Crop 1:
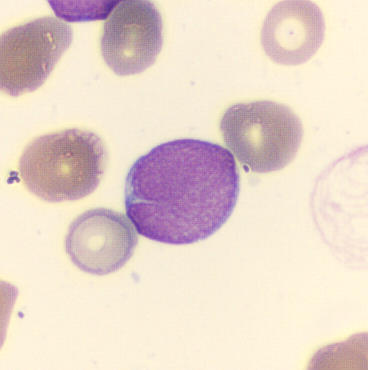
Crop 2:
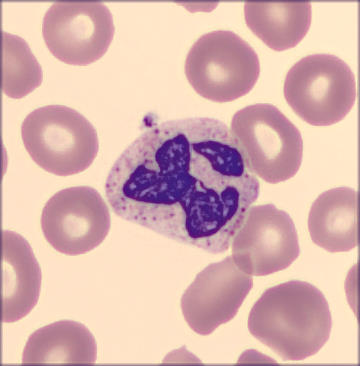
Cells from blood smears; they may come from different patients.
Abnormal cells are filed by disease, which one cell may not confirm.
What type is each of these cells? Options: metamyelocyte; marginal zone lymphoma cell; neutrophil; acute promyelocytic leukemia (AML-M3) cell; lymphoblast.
Crop 1: lymphoblast
Crop 2: neutrophil